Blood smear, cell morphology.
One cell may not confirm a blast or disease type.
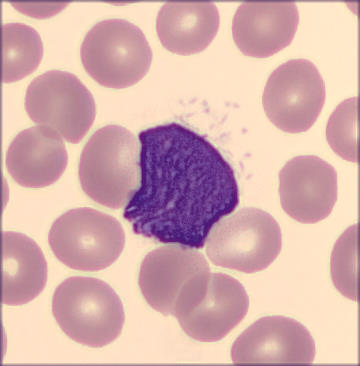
This is a lysed cell.